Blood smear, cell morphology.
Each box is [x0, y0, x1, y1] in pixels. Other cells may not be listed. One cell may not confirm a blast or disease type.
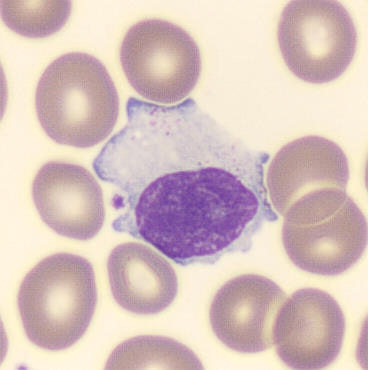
Large granular lymphocyte: [93, 94, 266, 268]